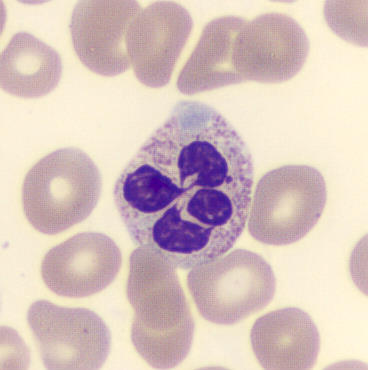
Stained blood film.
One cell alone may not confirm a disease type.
Neutrophil.